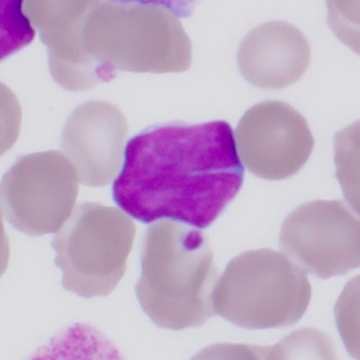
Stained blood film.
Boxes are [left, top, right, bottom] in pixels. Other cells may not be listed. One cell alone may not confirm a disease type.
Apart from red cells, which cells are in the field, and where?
Follicular lymphoma cell: [112, 117, 244, 226]